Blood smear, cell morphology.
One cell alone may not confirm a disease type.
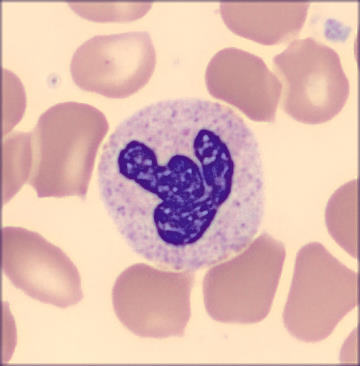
Neutrophil.